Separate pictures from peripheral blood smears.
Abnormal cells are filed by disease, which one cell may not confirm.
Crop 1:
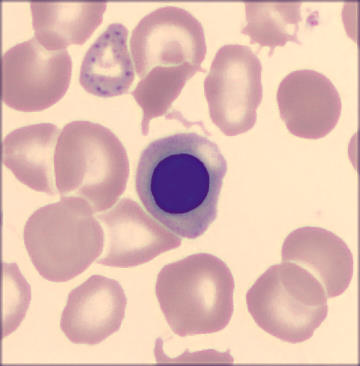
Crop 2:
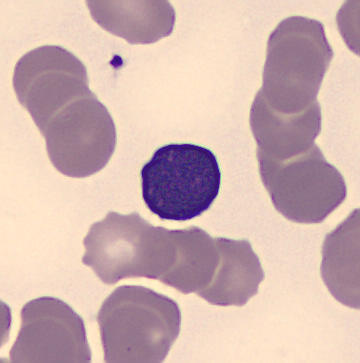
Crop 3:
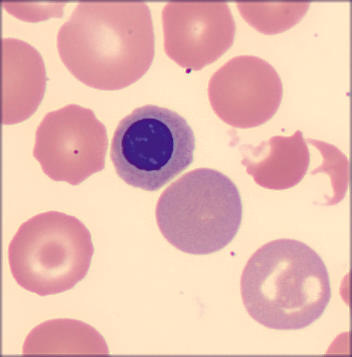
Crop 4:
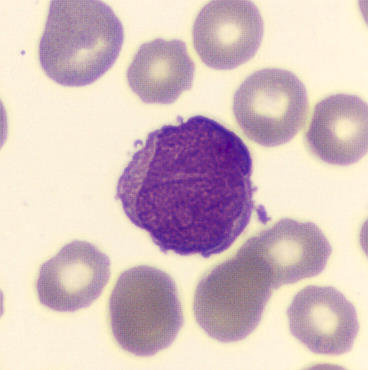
Crop 1: erythroblast
Crop 2: Sézary cell
Crop 3: erythroblast
Crop 4: acute promyelocytic leukemia (AML-M3) cell